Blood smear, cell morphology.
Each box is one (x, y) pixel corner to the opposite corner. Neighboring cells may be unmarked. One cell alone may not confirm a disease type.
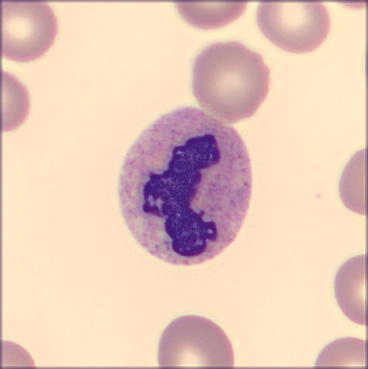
(116, 107) to (255, 266): neutrophil